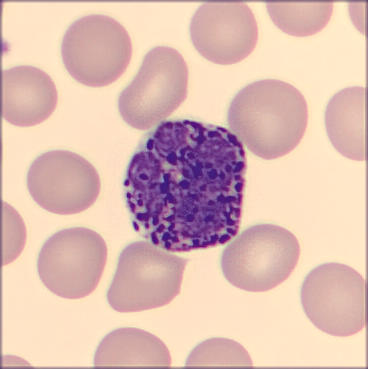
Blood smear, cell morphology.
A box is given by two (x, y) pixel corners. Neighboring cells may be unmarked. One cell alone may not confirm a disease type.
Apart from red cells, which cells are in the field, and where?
Basophil: (120, 117)-(248, 254)